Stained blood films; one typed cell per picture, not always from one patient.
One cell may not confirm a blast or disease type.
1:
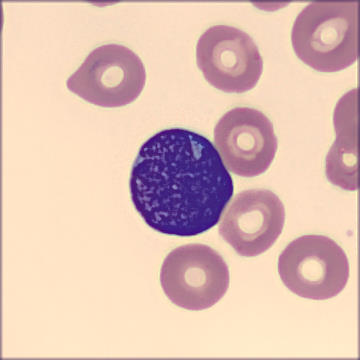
Lymphoblast.
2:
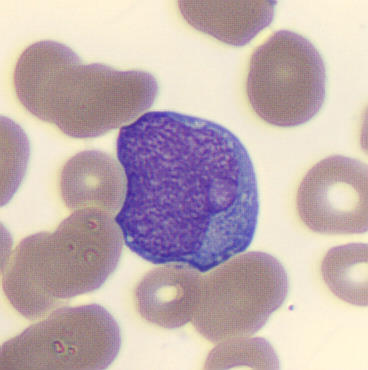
Myeloblast.
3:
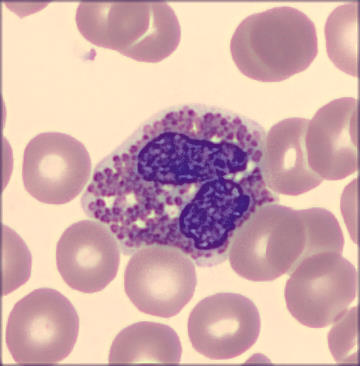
Eosinophil.
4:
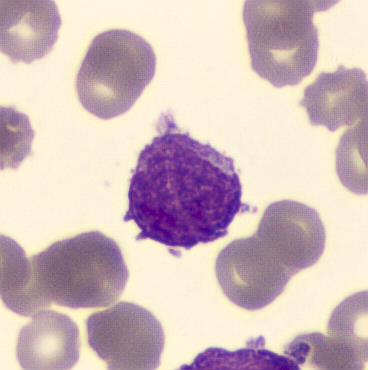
Acute promyelocytic leukemia (AML-M3) cell.
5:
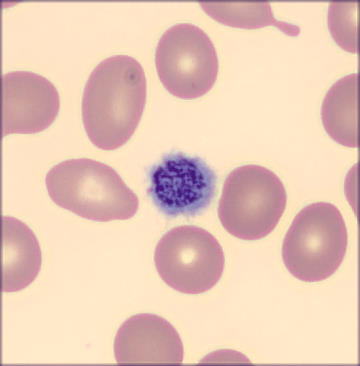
Giant platelet.
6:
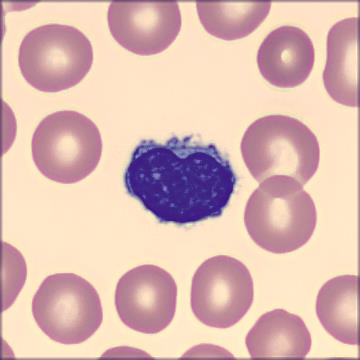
Chronic lymphocytic leukemia cell.
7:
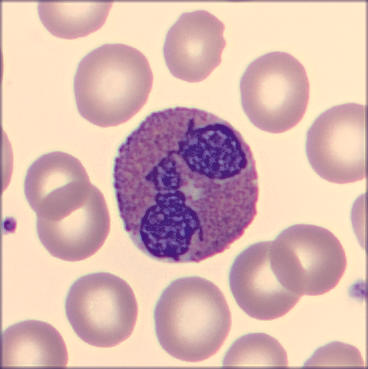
Eosinophil.
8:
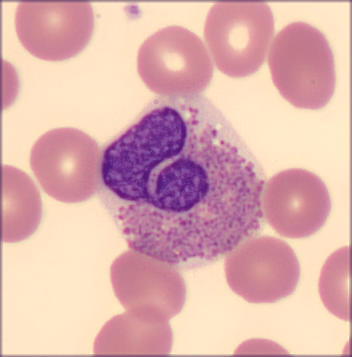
Eosinophil.